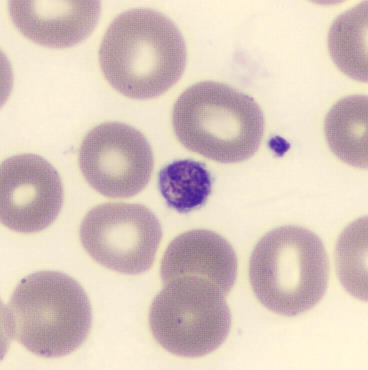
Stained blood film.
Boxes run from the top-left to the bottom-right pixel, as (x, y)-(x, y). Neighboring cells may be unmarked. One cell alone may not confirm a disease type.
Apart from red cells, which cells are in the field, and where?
Giant platelet: (143, 154)-(220, 219)